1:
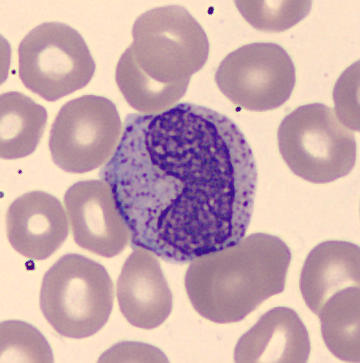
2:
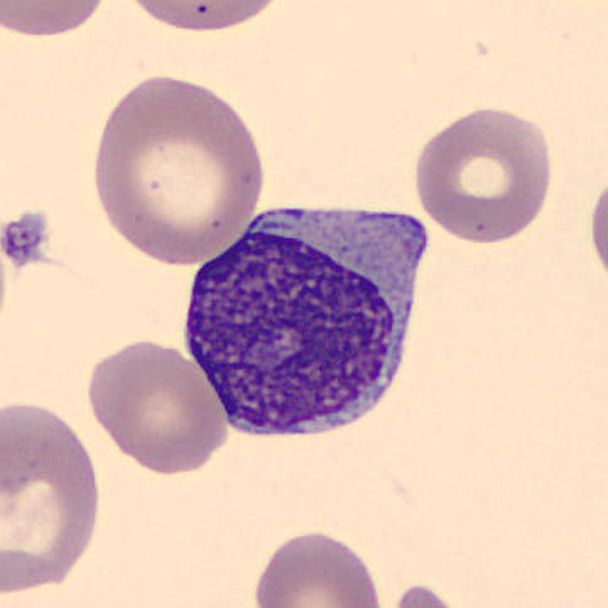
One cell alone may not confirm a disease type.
Separate pictures from peripheral blood smears.
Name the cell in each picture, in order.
1: metamyelocyte
2: myeloblast